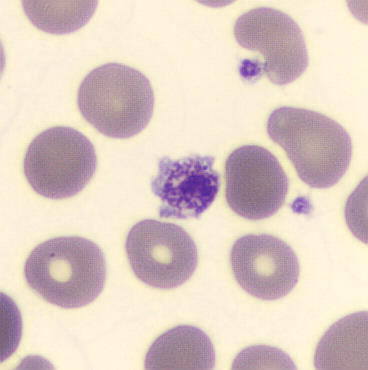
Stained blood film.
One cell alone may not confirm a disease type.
This is a giant platelet.